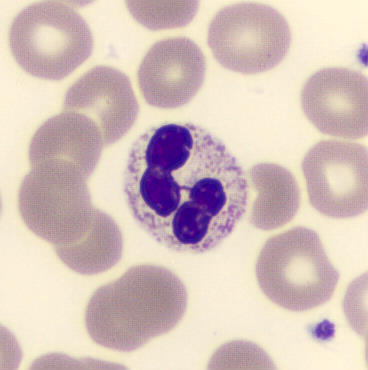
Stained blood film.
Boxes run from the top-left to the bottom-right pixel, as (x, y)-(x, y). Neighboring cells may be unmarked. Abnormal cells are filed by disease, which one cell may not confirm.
Neutrophil: (122, 120)-(248, 256)